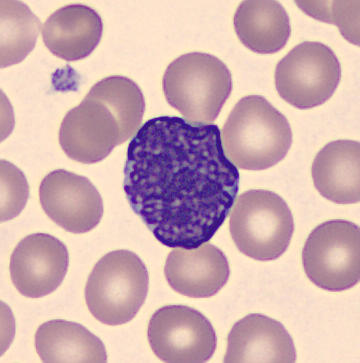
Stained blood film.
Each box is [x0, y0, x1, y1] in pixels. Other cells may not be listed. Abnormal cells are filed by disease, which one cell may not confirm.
[122, 113, 239, 247]: lymphoblast